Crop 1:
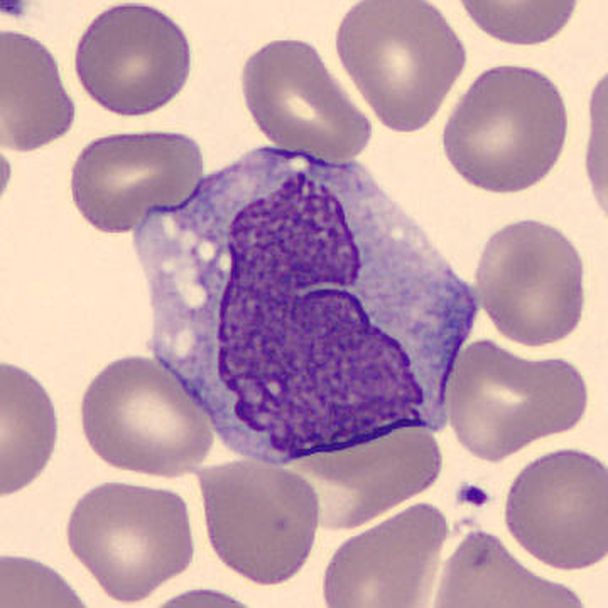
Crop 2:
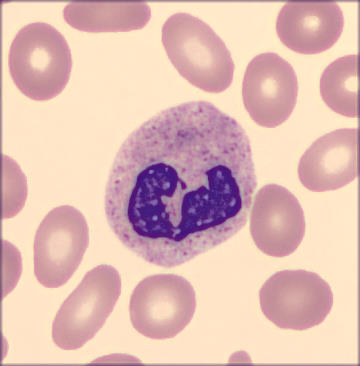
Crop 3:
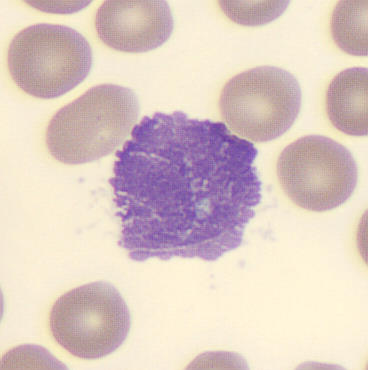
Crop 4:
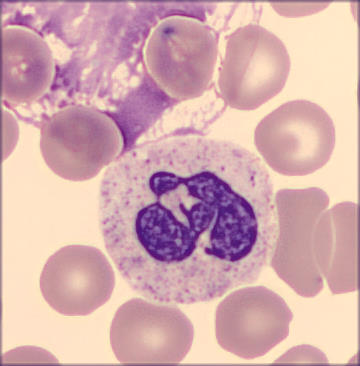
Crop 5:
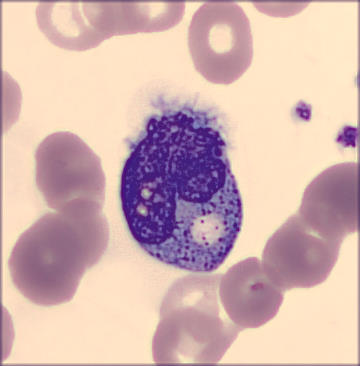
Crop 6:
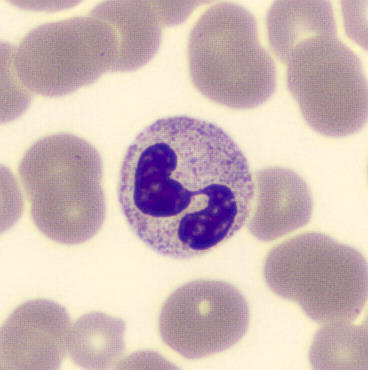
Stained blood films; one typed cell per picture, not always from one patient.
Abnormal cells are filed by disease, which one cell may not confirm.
Crop 1: monocyte
Crop 2: neutrophil
Crop 3: lysed cell
Crop 4: neutrophil
Crop 5: monocyte
Crop 6: neutrophil